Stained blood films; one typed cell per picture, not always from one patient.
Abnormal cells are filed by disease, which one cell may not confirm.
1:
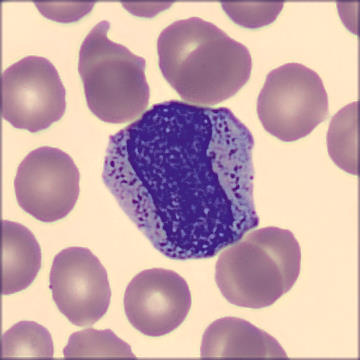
Acute promyelocytic leukemia (AML-M3) cell.
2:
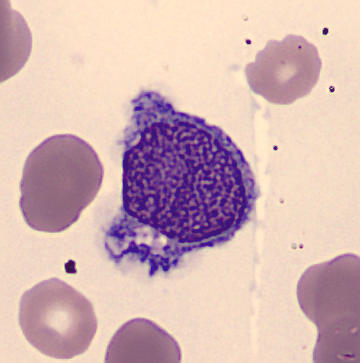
Monoblast.
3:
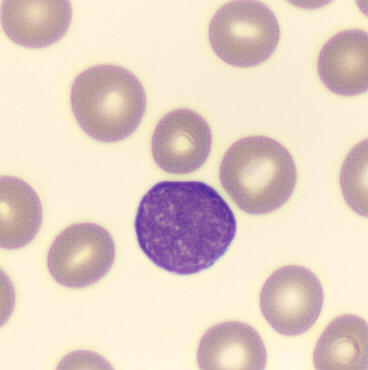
Follicular lymphoma cell.
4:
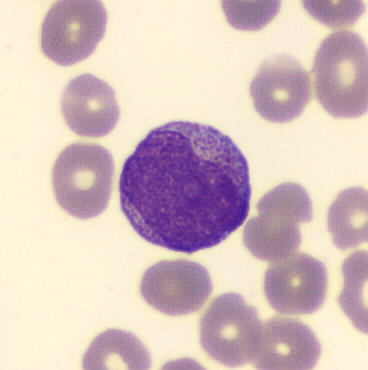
Acute promyelocytic leukemia (AML-M3) cell.
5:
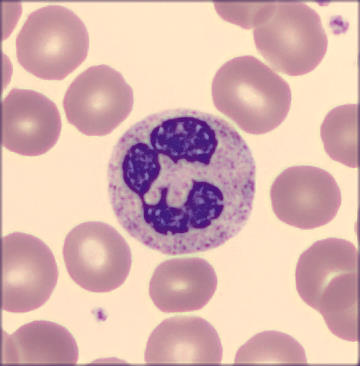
Neutrophil.
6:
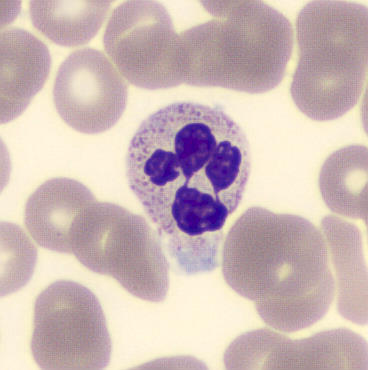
Neutrophil.
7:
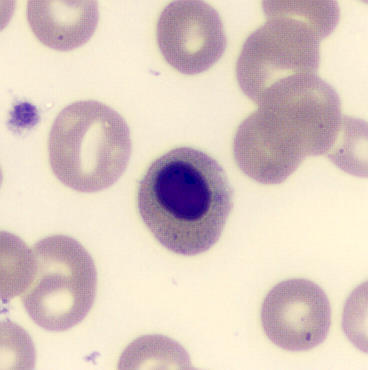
Erythroblast.
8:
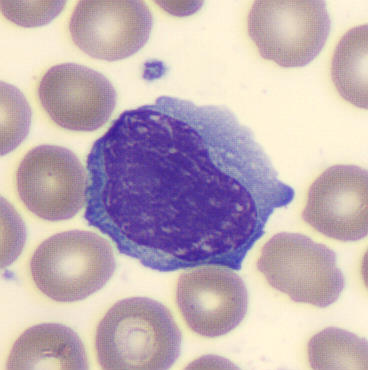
Hyperbasophilic/activated lymphocyte.